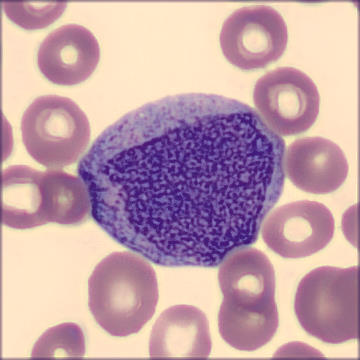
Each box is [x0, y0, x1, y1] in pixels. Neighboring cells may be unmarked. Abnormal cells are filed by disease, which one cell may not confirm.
Microscope photo of a blood film.
[74, 90, 291, 272]: acute promyelocytic leukemia (AML-M3) cell